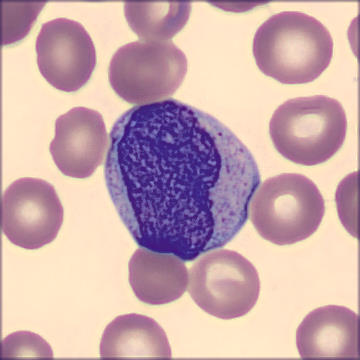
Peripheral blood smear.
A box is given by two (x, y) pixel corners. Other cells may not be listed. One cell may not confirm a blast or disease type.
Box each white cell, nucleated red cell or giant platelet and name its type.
Acute promyelocytic leukemia (AML-M3) cell: (103, 97)-(260, 260)